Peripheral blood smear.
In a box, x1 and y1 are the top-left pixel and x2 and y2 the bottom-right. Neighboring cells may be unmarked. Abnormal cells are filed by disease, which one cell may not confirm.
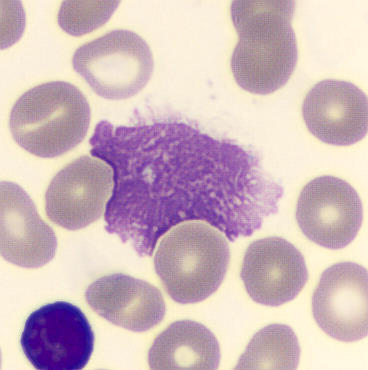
Lysed cell: x1=88 y1=101 x2=277 y2=259